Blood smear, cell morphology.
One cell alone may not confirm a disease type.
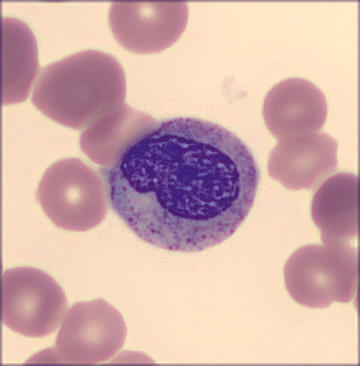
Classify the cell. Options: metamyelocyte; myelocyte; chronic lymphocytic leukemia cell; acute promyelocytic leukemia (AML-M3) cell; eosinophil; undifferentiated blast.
The cell is a metamyelocyte.